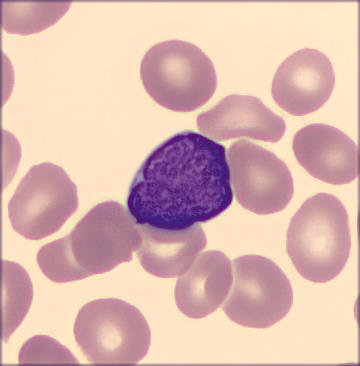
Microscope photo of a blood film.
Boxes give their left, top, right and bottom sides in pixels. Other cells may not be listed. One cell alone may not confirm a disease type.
left=126, top=128, right=233, bottom=241: lymphoblast